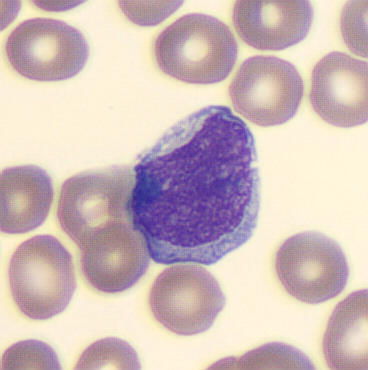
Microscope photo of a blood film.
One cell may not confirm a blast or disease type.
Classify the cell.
Undifferentiated blast.